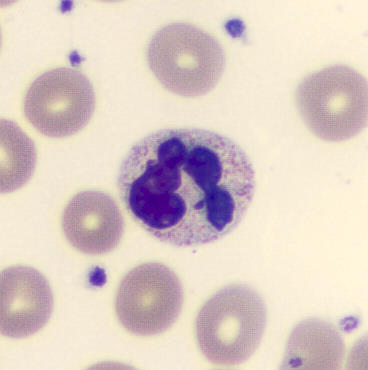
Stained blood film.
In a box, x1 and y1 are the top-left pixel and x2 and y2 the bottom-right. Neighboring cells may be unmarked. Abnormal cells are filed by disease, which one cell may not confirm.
Neutrophil: x1=117 y1=122 x2=259 y2=251